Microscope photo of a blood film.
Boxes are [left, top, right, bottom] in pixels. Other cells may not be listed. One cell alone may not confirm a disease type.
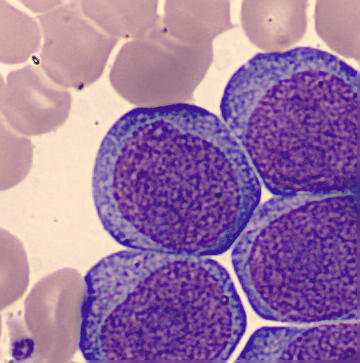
Monoblast: [74, 238, 247, 361]
Monoblast: [88, 100, 260, 261]